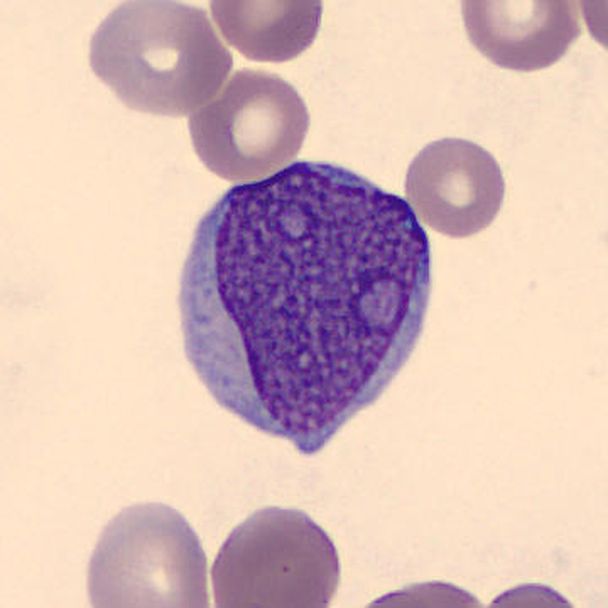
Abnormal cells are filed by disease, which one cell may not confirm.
Microscope photo of a blood film.
Myeloblast.